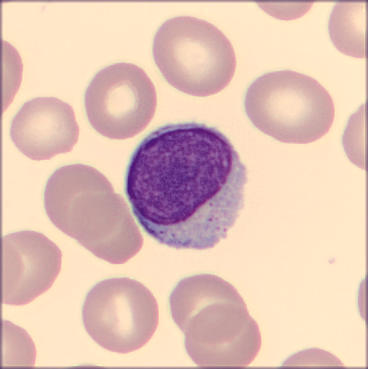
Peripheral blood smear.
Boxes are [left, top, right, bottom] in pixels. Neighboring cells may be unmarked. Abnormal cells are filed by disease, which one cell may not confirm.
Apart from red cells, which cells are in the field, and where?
Lymphocyte: [123, 120, 247, 251]